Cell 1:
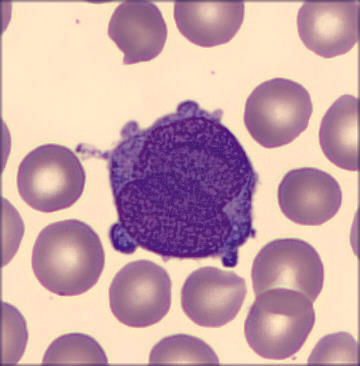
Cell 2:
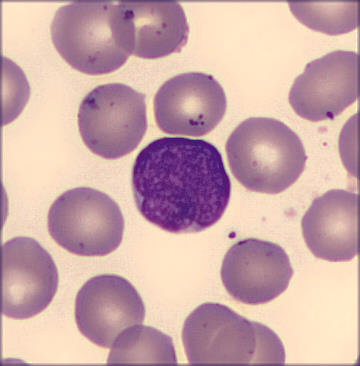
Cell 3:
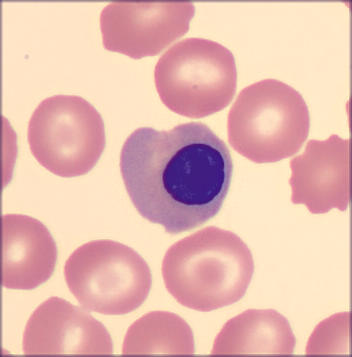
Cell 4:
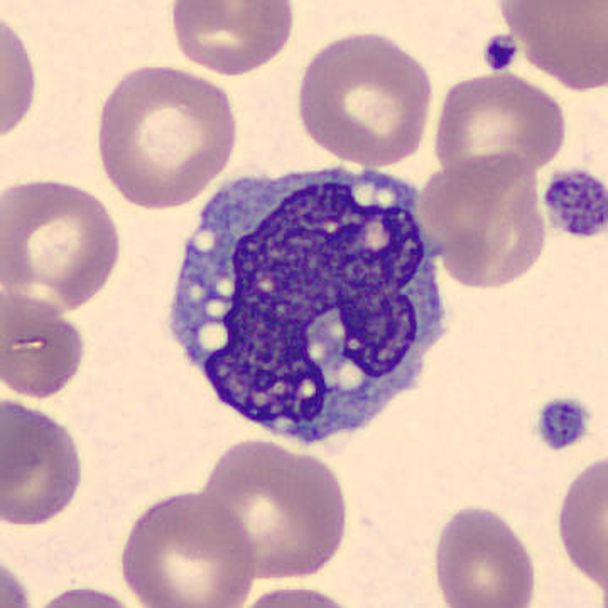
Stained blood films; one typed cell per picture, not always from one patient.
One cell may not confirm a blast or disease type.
Cell 1: acute promyelocytic leukemia (AML-M3) cell
Cell 2: follicular lymphoma cell
Cell 3: erythroblast
Cell 4: monocyte